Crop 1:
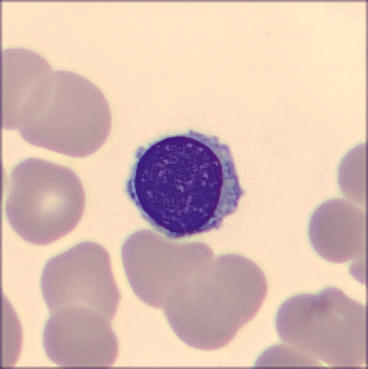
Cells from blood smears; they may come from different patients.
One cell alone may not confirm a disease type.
Marginal zone lymphoma cell.
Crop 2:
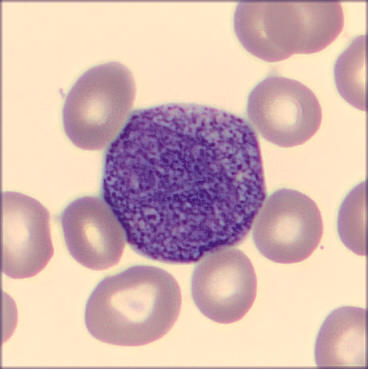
Myeloblast.
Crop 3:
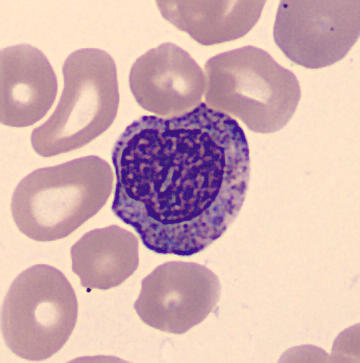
Myelocyte.
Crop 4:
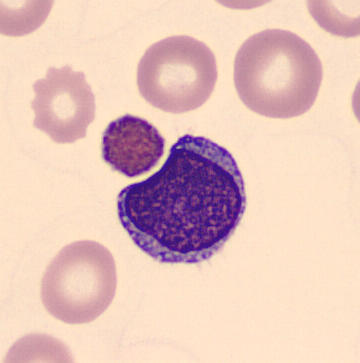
Marginal zone lymphoma cell.
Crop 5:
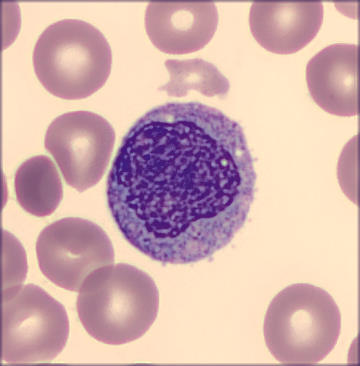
Monocyte.
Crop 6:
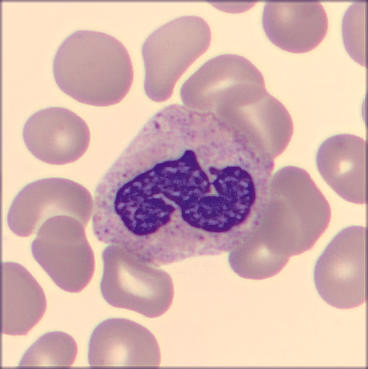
Neutrophil.